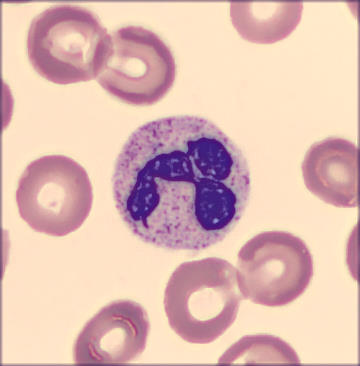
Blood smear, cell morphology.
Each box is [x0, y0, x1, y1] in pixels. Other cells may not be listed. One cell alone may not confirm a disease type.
Neutrophil: [111, 114, 251, 255]